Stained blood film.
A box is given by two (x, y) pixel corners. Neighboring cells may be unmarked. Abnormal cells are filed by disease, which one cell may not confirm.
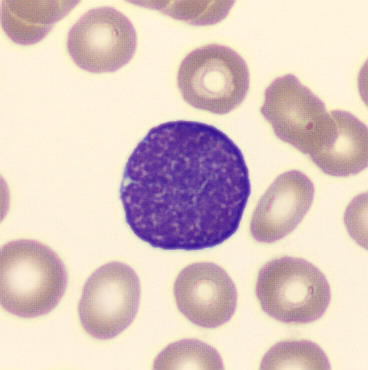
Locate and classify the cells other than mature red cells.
Mantle cell lymphoma cell: (116, 117)-(254, 254)